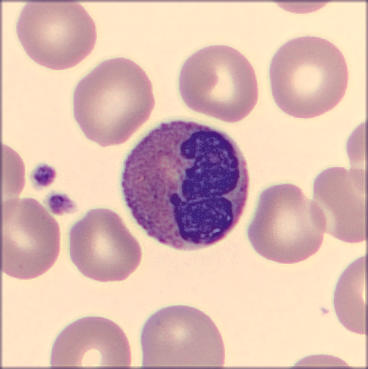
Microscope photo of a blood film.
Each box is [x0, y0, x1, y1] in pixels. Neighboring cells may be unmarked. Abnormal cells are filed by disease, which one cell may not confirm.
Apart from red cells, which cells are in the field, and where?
Eosinophil: [118, 118, 250, 249]